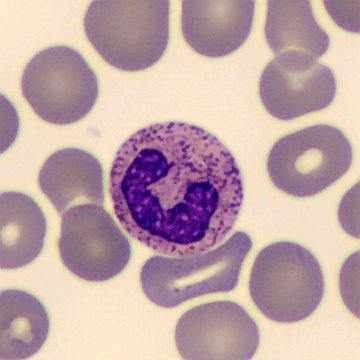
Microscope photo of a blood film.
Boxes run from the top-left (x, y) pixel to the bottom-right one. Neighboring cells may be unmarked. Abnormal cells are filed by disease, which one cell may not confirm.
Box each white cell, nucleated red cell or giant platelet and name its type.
Neutrophil: (106, 118) to (247, 258)